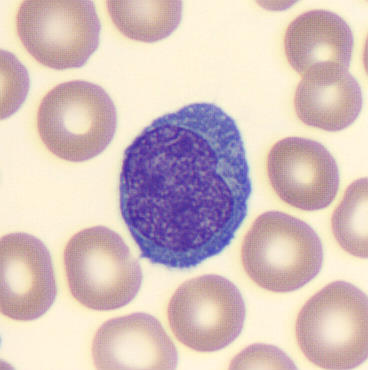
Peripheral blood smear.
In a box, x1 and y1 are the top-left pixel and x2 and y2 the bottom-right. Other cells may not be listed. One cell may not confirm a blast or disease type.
Hyperbasophilic/activated lymphocyte: x1=114 y1=101 x2=257 y2=271